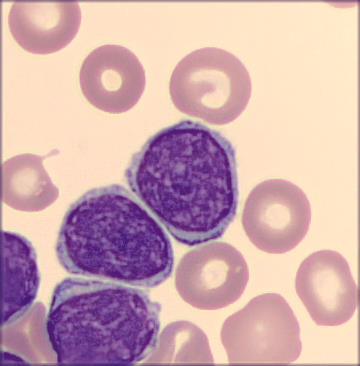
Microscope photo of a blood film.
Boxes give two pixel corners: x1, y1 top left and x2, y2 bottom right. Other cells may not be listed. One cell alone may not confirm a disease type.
x1=46 y1=276 x2=161 y2=365: chronic lymphocytic leukemia cell
x1=54 y1=182 x2=173 y2=288: chronic lymphocytic leukemia cell
x1=125 y1=118 x2=240 y2=245: chronic lymphocytic leukemia cell
3 cells are marked: chronic lymphocytic leukemia cell (3).